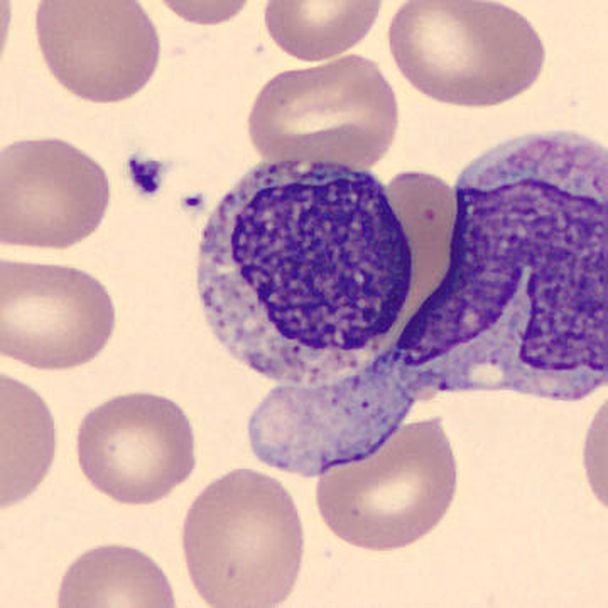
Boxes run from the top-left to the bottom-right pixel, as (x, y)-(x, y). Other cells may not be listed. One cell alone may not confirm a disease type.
Peripheral blood smear.
(193, 152)-(423, 407): myelocyte
(426, 136)-(578, 412): monocyte